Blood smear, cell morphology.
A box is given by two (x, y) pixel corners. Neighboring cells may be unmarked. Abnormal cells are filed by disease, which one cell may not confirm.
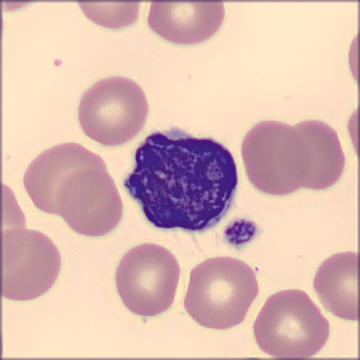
(125, 125)-(238, 232): lymphocyte